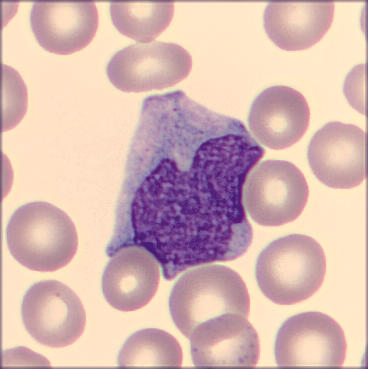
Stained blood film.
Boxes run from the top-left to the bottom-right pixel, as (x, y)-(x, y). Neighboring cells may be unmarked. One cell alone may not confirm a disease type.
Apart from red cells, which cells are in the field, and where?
Monocyte: (109, 89)-(264, 281)